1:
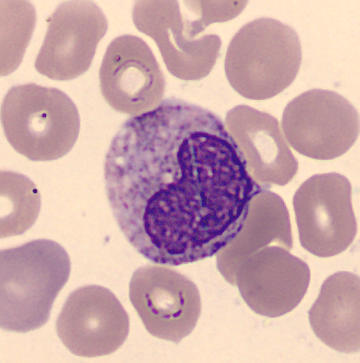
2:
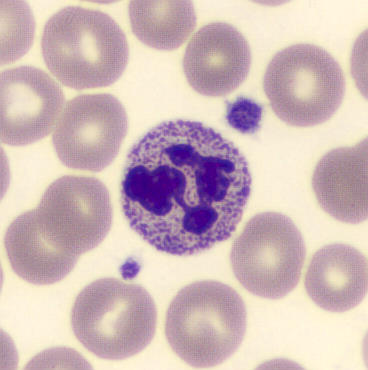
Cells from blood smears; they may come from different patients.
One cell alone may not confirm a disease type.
1: myelocyte
2: neutrophil